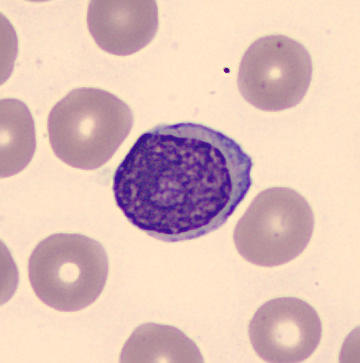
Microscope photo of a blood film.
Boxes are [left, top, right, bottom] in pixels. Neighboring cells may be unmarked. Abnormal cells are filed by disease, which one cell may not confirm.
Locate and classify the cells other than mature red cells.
Chronic lymphocytic leukemia cell: [113, 119, 253, 244]